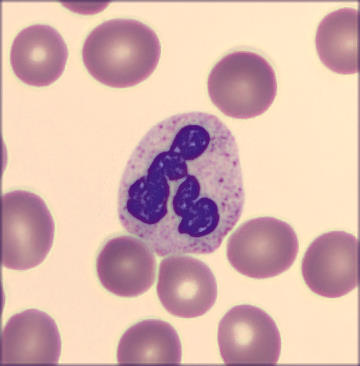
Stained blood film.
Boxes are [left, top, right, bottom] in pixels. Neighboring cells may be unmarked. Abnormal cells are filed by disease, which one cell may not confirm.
[116, 109, 245, 259]: neutrophil